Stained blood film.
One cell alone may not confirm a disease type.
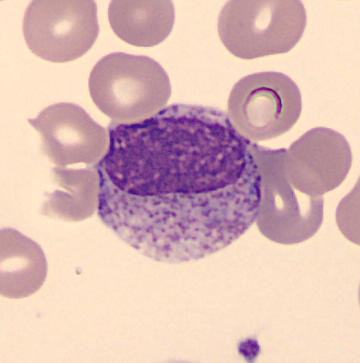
Myelocyte.